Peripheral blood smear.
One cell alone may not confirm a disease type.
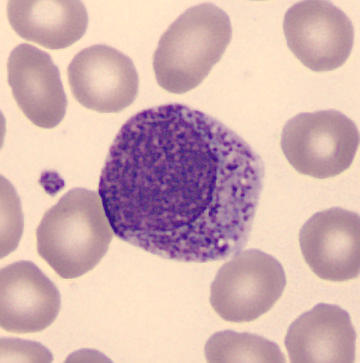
The cell is a promyelocyte.